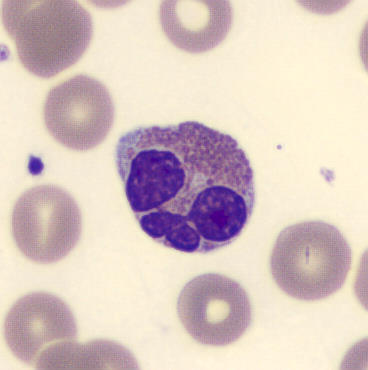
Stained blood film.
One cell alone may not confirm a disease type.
The cell is an eosinophil.